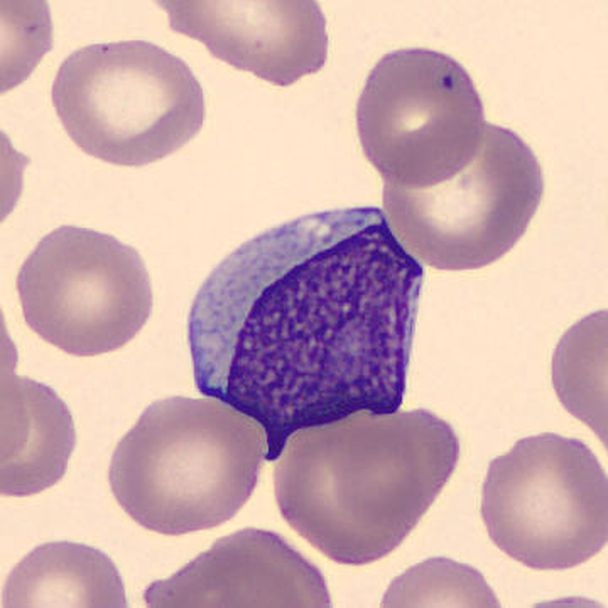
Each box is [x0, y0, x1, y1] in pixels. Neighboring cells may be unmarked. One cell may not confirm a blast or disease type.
Peripheral blood smear.
Myeloblast: [187, 202, 426, 455]